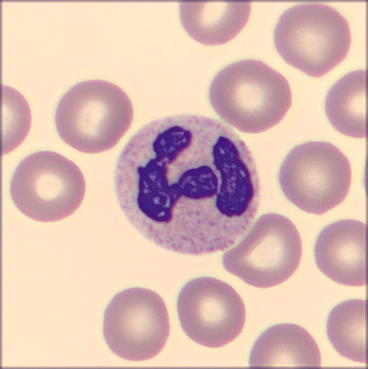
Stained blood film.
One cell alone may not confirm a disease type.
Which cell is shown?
The cell is a neutrophil.